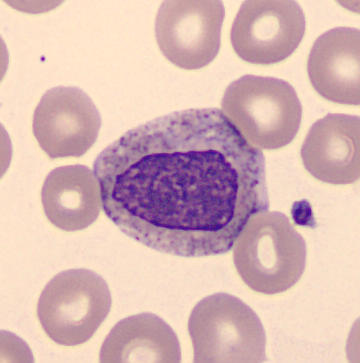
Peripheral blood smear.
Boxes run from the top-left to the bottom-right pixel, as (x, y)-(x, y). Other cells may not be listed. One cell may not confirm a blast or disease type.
Myelocyte: (91, 103)-(264, 258)